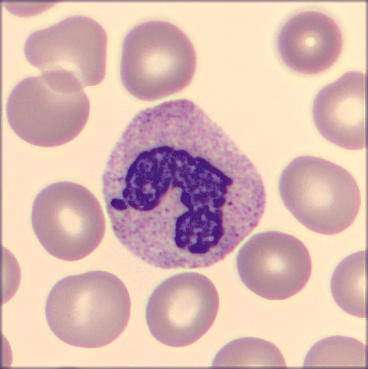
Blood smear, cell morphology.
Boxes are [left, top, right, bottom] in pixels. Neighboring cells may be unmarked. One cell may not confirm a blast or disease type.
[100, 100, 264, 272]: neutrophil